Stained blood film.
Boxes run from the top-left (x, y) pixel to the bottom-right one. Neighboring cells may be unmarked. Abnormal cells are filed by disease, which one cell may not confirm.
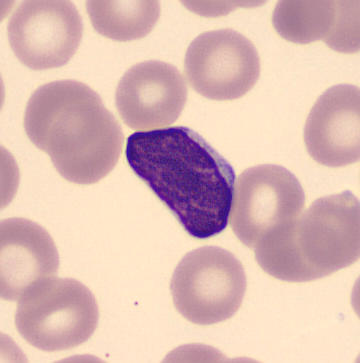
(125, 123) to (236, 237): chronic lymphocytic leukemia cell